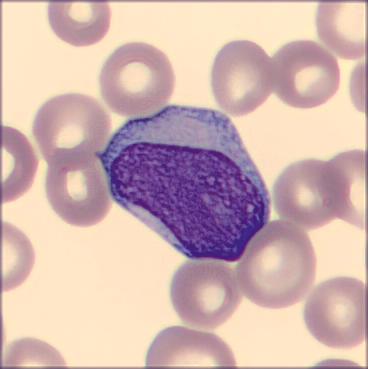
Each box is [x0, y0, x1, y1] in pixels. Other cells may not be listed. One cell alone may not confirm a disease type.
Blood smear, cell morphology.
Myeloblast: [99, 102, 270, 261]